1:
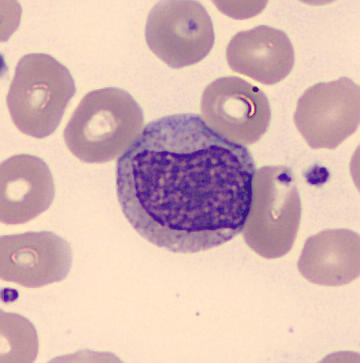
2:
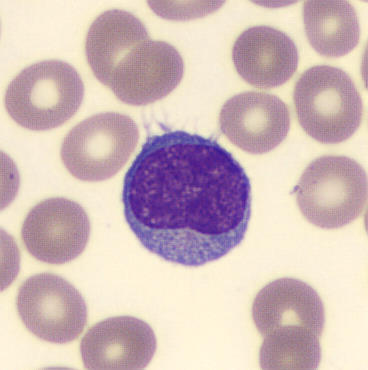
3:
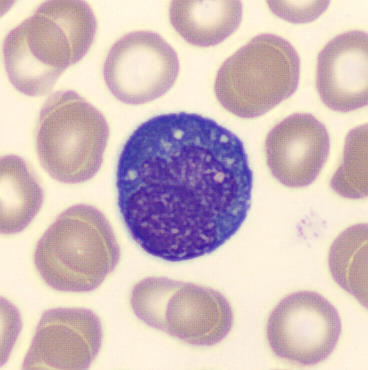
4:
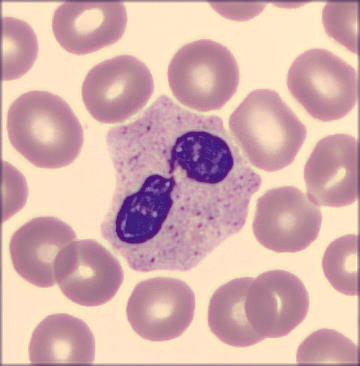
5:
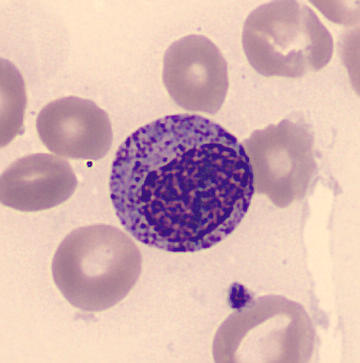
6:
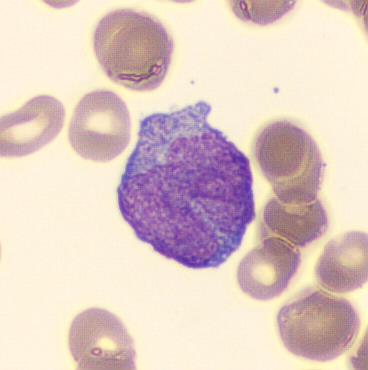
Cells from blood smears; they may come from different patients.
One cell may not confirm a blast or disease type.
1: myelocyte
2: hyperbasophilic/activated lymphocyte
3: hyperbasophilic/activated lymphocyte
4: neutrophil
5: myelocyte
6: acute promyelocytic leukemia (AML-M3) cell